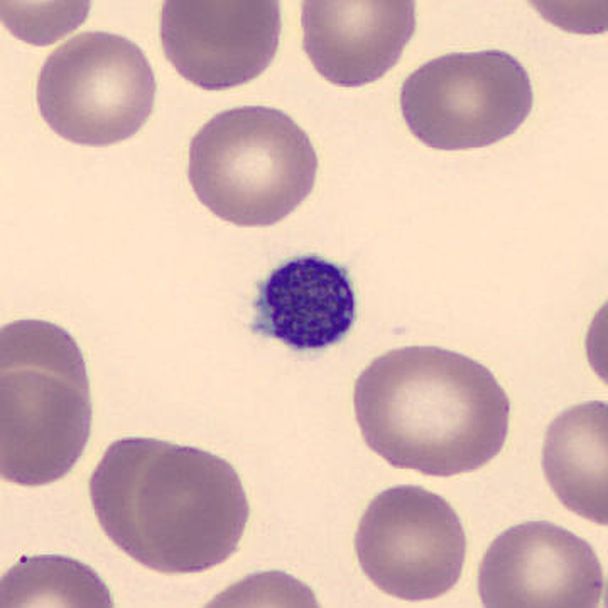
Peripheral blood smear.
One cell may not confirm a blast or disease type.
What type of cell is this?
Giant platelet.